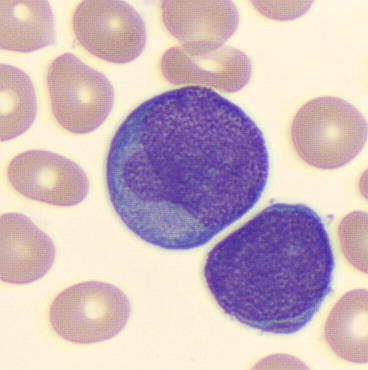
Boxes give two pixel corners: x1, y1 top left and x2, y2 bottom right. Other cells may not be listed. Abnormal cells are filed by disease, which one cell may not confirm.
Blood smear, cell morphology.
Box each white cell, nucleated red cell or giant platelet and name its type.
Myeloblast: x1=101 y1=85 x2=273 y2=252
Myeloblast: x1=201 y1=199 x2=337 y2=336